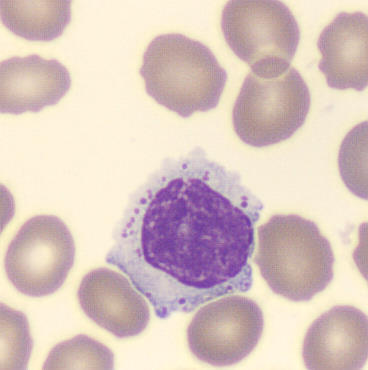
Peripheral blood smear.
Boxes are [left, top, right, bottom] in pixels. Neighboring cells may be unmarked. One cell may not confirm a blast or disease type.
Large granular lymphocyte: [106, 155, 264, 316]